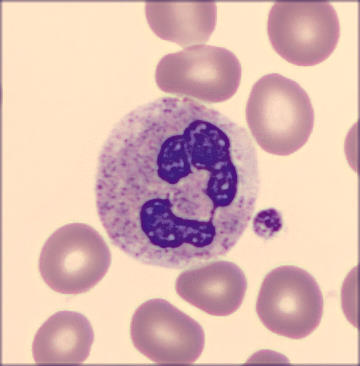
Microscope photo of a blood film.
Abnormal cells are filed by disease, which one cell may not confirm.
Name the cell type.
The cell is a neutrophil.